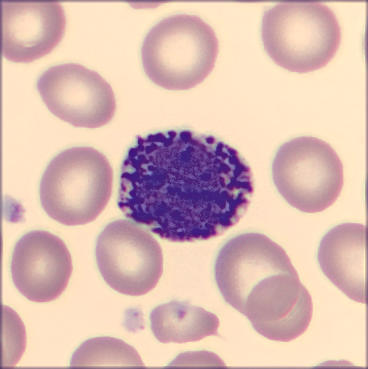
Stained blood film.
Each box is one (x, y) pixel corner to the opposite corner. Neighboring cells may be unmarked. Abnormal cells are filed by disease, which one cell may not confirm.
Basophil: (116, 124) to (253, 244)